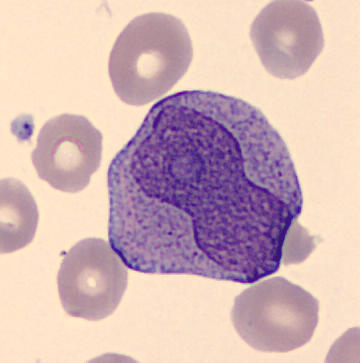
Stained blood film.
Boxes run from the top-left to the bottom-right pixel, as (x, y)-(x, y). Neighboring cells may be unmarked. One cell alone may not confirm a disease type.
(108, 86)-(305, 287): acute promyelocytic leukemia (AML-M3) cell